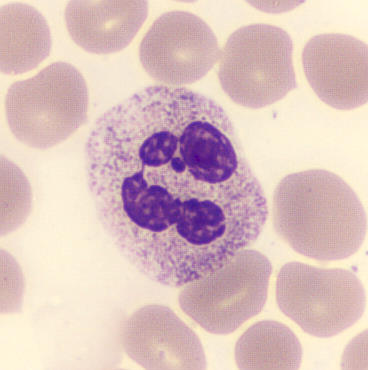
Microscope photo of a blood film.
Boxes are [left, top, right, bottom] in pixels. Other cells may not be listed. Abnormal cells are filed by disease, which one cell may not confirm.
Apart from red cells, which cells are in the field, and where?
Neutrophil: [83, 81, 266, 290]